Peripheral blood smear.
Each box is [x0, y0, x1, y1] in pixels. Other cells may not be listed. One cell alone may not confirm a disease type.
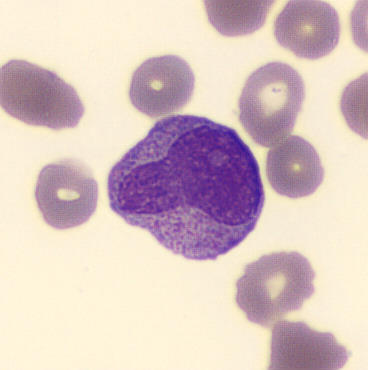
Acute promyelocytic leukemia (AML-M3) cell: [105, 112, 267, 263]